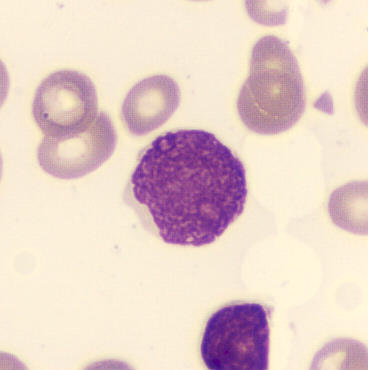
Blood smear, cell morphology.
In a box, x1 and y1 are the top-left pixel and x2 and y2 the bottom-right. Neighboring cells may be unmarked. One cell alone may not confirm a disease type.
Lymphoblast: x1=124 y1=125 x2=251 y2=250